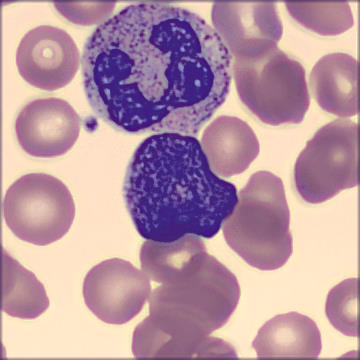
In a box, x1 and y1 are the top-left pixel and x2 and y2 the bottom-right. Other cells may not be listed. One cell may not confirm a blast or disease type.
Stained blood film.
x1=122 y1=131 x2=236 y2=244: lymphoblast